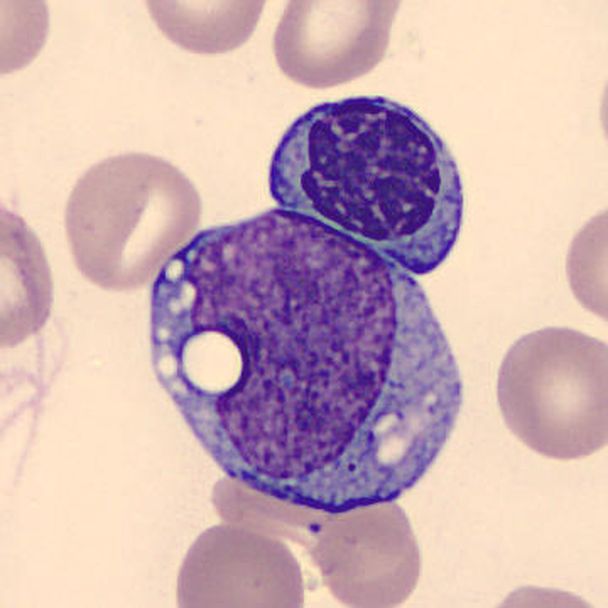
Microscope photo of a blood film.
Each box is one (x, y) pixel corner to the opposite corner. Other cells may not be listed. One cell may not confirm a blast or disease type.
Myeloblast: (146, 201) to (467, 523)
Erythroblast: (268, 92) to (496, 260)